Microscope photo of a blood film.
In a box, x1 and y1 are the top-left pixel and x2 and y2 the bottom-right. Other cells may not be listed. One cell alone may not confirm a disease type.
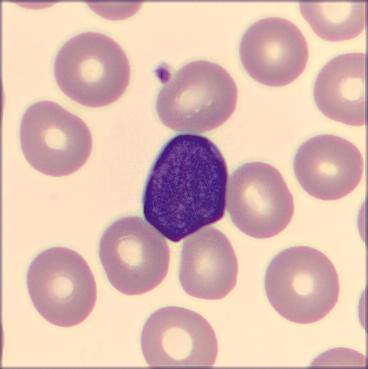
Follicular lymphoma cell: x1=139 y1=133 x2=229 y2=241